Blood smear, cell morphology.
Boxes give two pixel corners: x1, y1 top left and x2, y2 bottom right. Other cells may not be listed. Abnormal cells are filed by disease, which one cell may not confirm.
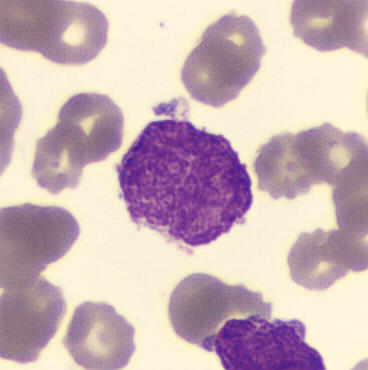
x1=114 y1=99 x2=253 y2=254: acute promyelocytic leukemia (AML-M3) cell